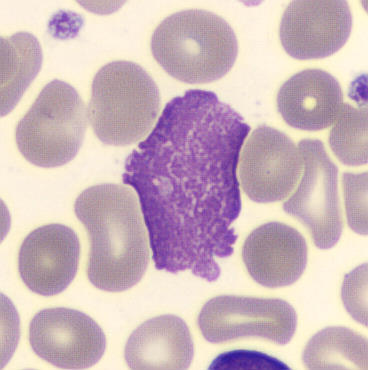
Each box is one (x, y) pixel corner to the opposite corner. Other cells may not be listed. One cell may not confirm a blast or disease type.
Blood smear, cell morphology.
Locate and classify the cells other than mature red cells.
Lysed cell: (120, 88) to (254, 280)